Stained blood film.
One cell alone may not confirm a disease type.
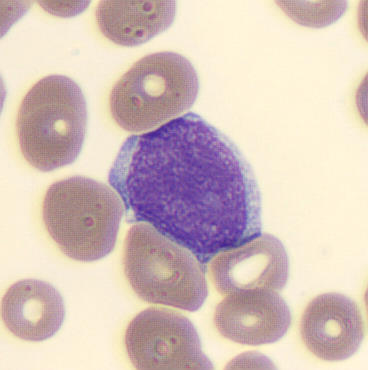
The cell is an undifferentiated blast.